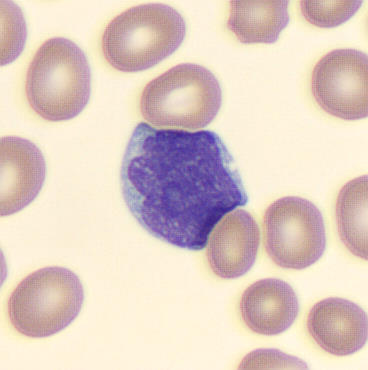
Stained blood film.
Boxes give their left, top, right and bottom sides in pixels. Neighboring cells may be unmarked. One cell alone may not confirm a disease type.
left=116, top=116, right=250, bottom=254: lymphoblast